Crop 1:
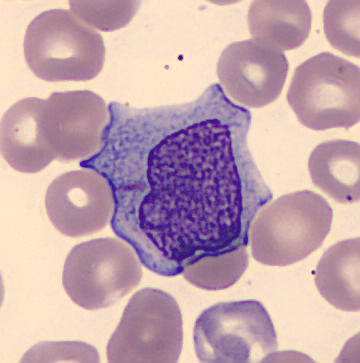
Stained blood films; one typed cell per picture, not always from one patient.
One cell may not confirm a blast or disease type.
Myeloblast.
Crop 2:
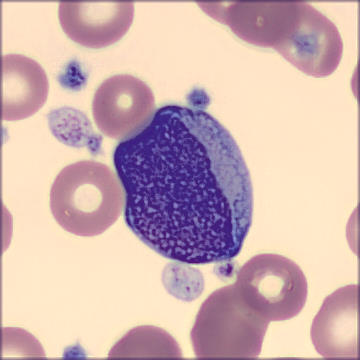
Myeloblast.
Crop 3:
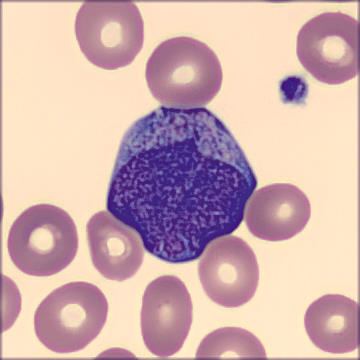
Myeloblast.
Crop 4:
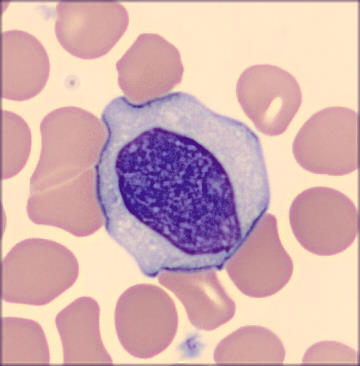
Marginal zone lymphoma cell.
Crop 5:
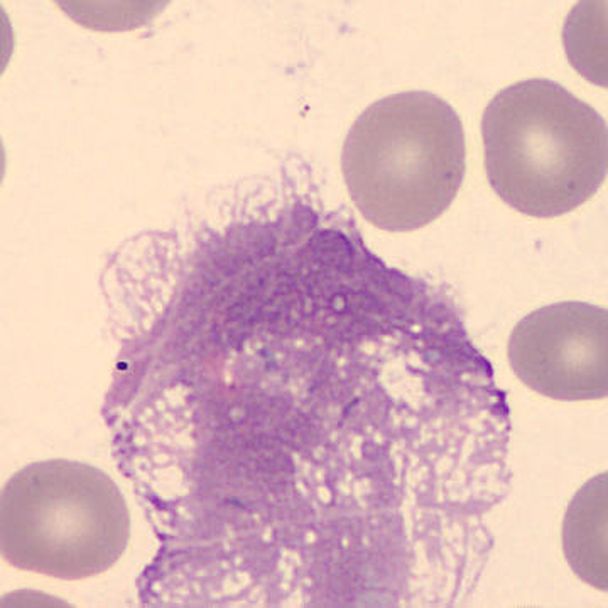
Lysed cell.
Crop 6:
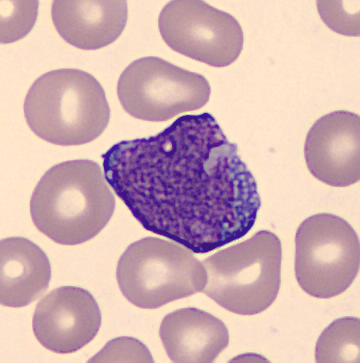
Lymphoblast.